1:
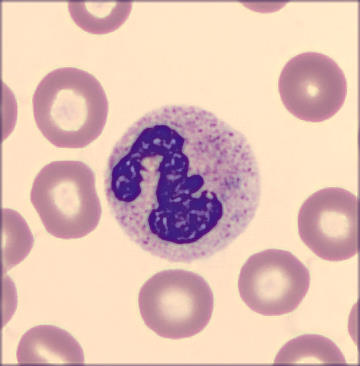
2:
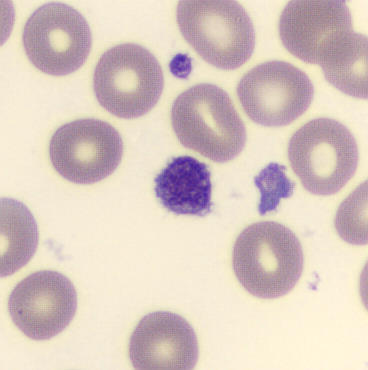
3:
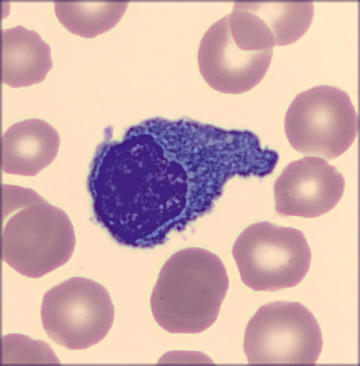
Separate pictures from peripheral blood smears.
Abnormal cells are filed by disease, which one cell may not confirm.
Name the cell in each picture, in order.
1: neutrophil
2: giant platelet
3: hyperbasophilic/activated lymphocyte